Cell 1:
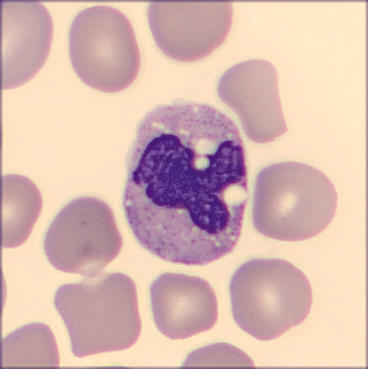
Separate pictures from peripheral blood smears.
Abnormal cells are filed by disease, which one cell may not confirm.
Neutrophil.
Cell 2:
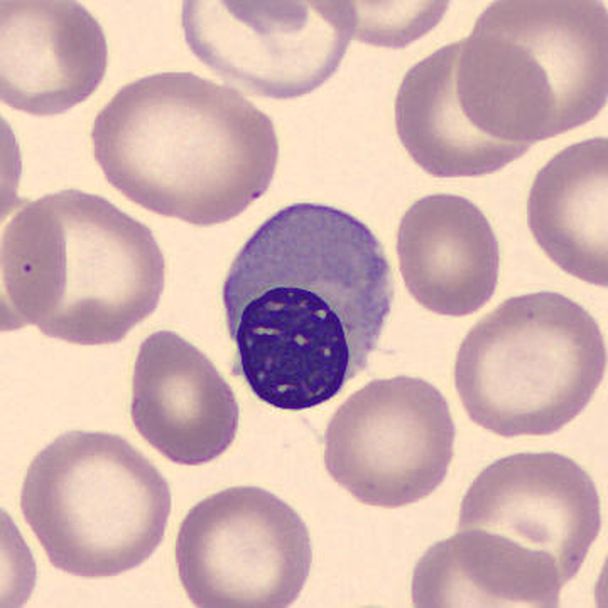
Erythroblast.